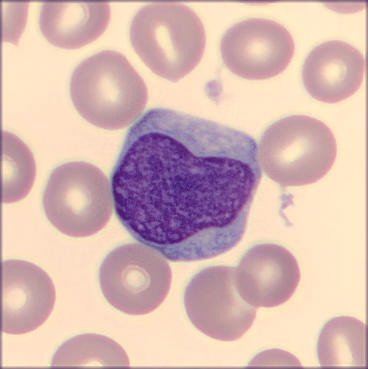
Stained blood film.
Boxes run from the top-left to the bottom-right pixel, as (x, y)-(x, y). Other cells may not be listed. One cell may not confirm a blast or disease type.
Hyperbasophilic/activated lymphocyte: (105, 108)-(259, 263)